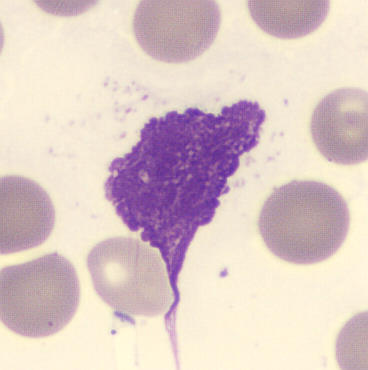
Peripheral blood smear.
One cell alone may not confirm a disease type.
The cell is a lysed cell.